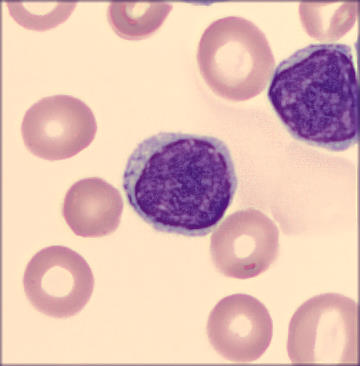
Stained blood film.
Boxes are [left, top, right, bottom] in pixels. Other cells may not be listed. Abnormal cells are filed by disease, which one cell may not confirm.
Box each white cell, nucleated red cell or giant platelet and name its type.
Chronic lymphocytic leukemia cell: [122, 130, 237, 237]
Chronic lymphocytic leukemia cell: [266, 43, 358, 152]